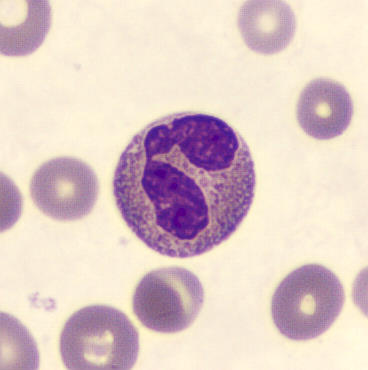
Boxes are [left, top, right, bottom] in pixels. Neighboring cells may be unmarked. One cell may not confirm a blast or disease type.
Stained blood film.
Eosinophil: [111, 106, 258, 259]